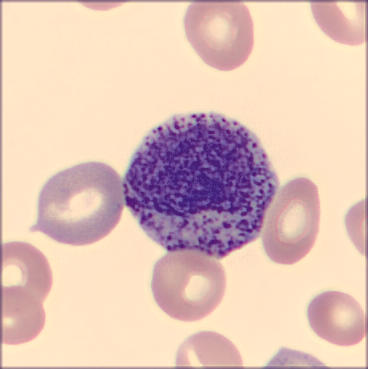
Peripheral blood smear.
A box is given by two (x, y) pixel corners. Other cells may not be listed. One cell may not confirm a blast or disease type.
Myelocyte: (120, 107)-(278, 260)